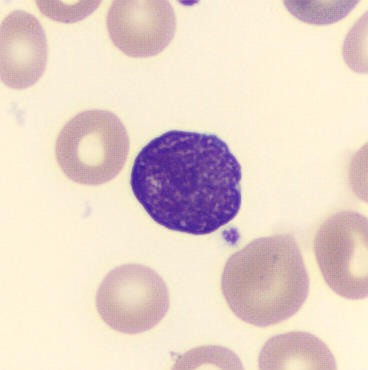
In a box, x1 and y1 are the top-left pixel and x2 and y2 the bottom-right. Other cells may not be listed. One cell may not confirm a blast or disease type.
Peripheral blood smear.
Mantle cell lymphoma cell: x1=129 y1=126 x2=245 y2=236